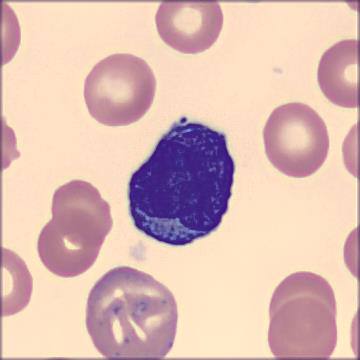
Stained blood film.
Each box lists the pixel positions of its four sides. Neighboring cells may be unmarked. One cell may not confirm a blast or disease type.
Acute promyelocytic leukemia (AML-M3) cell: left=126, top=116, right=237, bottom=247